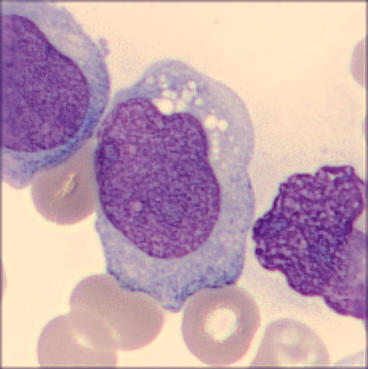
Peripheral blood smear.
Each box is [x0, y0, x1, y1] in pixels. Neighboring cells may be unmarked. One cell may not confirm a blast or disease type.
[4, 12, 89, 183]: monocyte
[88, 56, 256, 314]: monoblast